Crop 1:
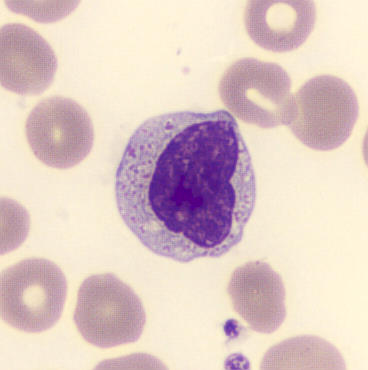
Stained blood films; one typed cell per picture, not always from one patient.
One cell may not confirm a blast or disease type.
Large granular lymphocyte.
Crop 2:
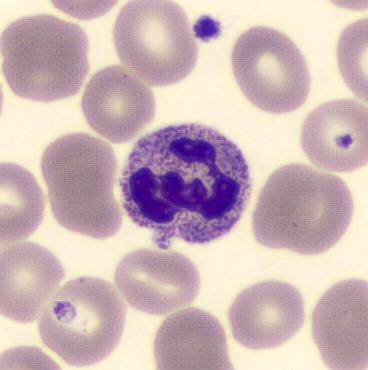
Neutrophil.